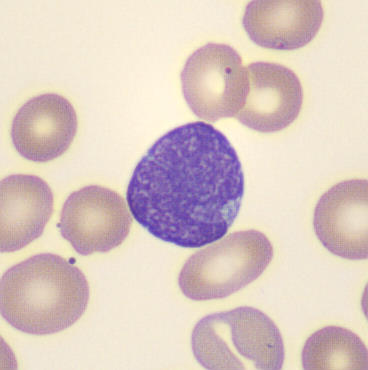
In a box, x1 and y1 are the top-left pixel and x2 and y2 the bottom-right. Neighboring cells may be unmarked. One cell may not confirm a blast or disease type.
Blood smear, cell morphology.
x1=124 y1=117 x2=248 y2=250: undifferentiated blast